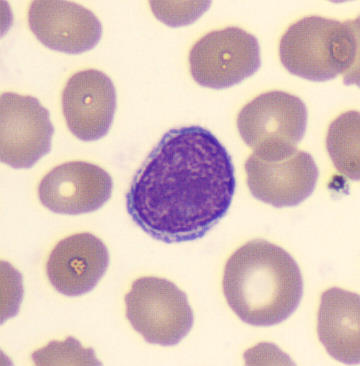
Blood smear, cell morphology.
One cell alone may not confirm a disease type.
The cell is a lymphocyte.